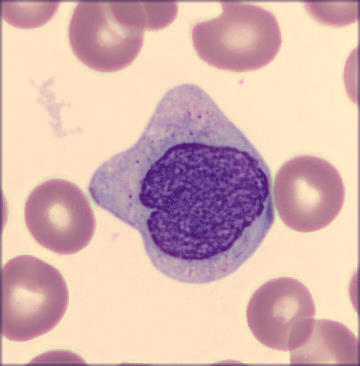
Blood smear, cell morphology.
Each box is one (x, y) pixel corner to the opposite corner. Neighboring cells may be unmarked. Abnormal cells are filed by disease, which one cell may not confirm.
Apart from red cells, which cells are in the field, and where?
Monocyte: (90, 84) to (271, 287)